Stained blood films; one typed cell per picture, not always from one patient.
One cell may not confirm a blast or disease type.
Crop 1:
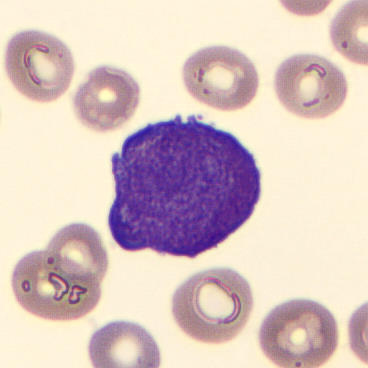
Acute promyelocytic leukemia (AML-M3) cell.
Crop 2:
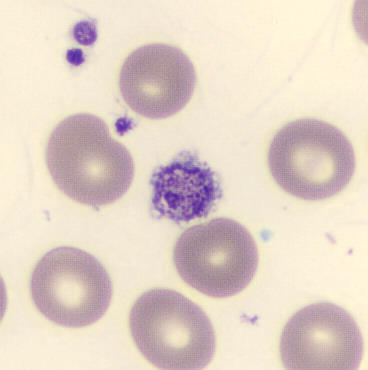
Giant platelet.
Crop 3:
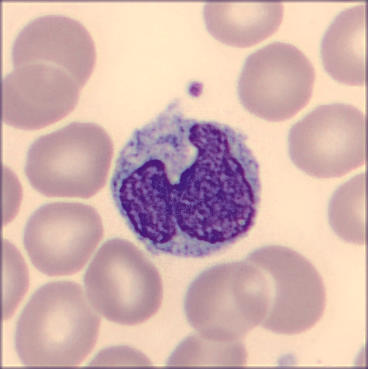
Monocyte.
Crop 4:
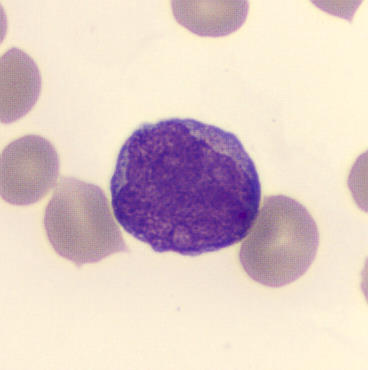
Acute promyelocytic leukemia (AML-M3) cell.
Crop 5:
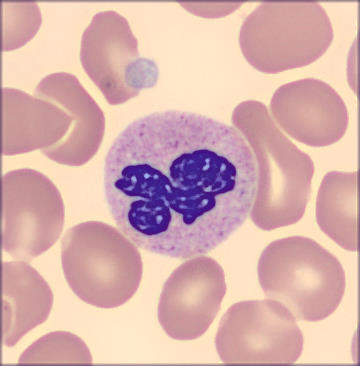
Neutrophil.
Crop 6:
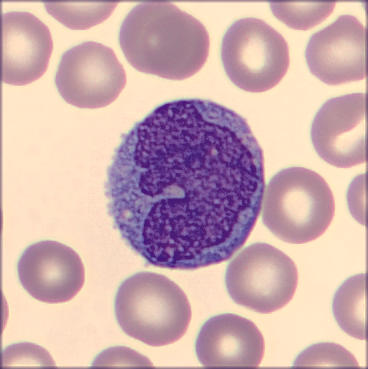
Monocyte.